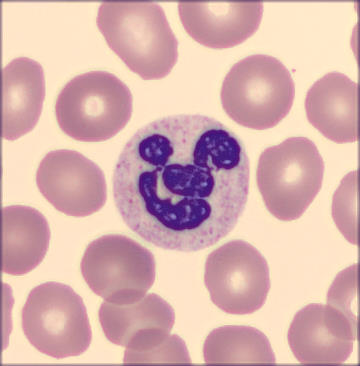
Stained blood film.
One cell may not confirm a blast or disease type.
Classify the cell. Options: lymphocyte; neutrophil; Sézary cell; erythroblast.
Neutrophil.